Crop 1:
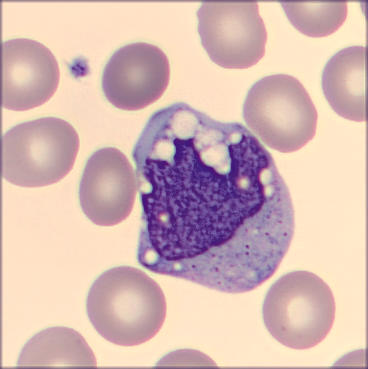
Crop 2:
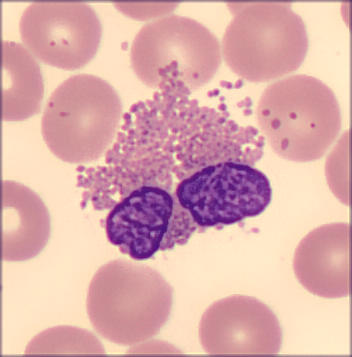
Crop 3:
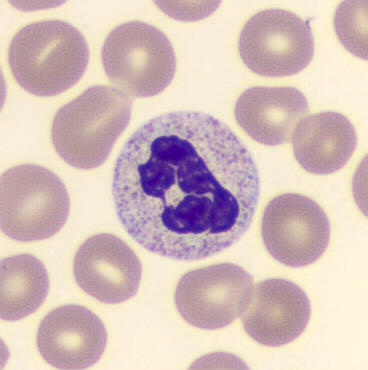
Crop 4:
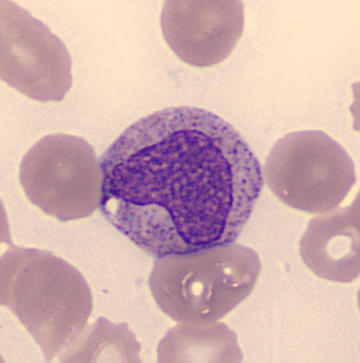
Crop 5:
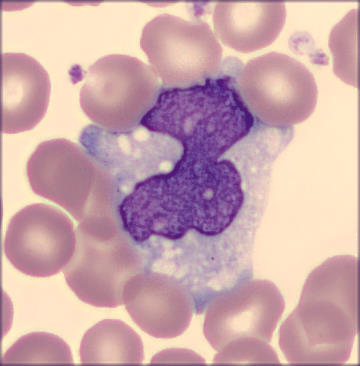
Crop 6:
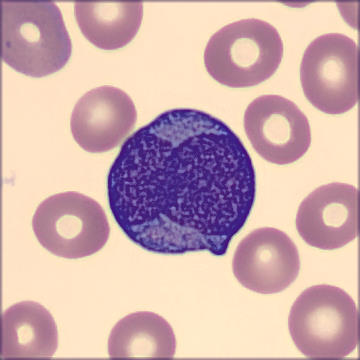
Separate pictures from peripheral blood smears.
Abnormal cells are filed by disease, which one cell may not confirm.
Crop 1: monocyte
Crop 2: eosinophil
Crop 3: neutrophil
Crop 4: myelocyte
Crop 5: monocyte
Crop 6: acute promyelocytic leukemia (AML-M3) cell